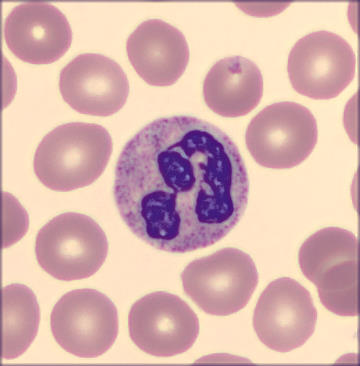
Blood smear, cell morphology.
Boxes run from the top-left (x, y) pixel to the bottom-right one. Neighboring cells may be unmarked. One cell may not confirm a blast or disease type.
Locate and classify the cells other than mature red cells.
Neutrophil: (111, 114) to (251, 257)